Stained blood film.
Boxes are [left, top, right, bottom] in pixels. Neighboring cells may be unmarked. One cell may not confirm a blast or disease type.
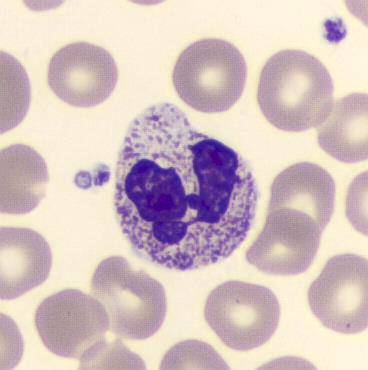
Neutrophil: [111, 103, 260, 273]